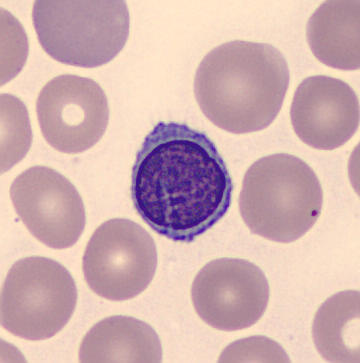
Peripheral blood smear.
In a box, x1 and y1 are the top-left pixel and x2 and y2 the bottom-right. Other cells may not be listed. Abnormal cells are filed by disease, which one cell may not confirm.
Chronic lymphocytic leukemia cell: x1=129 y1=120 x2=232 y2=243